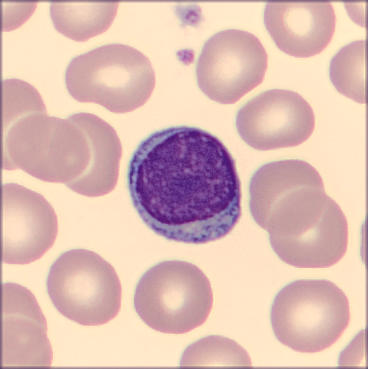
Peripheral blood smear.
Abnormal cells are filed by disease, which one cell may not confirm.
Cell type: lymphocyte.